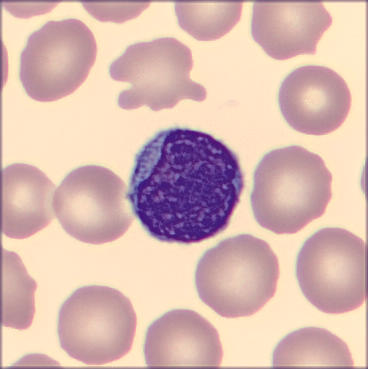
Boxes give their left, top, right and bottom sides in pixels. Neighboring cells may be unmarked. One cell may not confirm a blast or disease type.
Blood smear, cell morphology.
left=126, top=124, right=244, bottom=245: lymphocyte